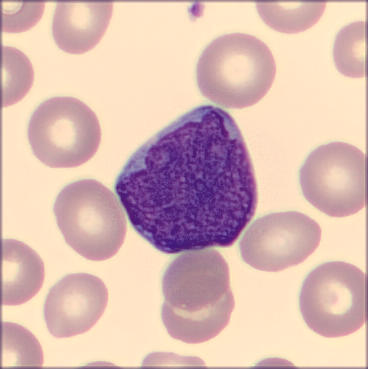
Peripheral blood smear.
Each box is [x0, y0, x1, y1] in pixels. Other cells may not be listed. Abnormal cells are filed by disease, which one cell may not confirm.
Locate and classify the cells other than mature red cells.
Lymphoblast: [114, 102, 258, 256]